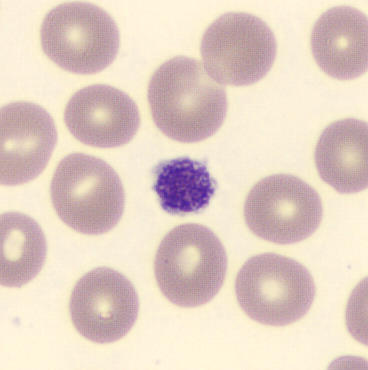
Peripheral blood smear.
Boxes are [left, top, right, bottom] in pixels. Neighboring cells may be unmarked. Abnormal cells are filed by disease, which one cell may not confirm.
Giant platelet: [149, 154, 217, 217]